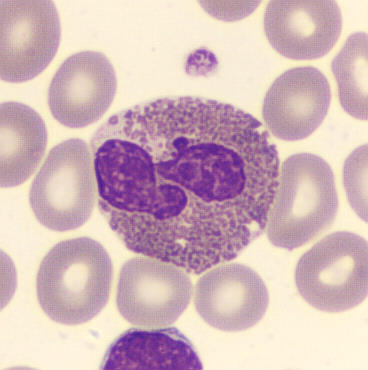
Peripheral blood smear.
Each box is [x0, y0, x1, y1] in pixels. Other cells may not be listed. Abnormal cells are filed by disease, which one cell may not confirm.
[90, 89, 282, 279]: eosinophil